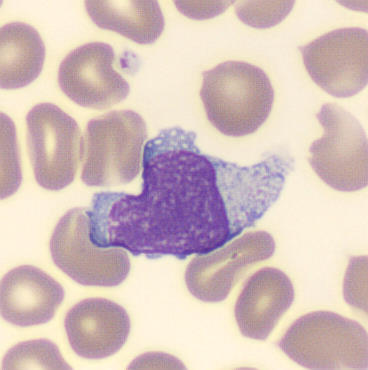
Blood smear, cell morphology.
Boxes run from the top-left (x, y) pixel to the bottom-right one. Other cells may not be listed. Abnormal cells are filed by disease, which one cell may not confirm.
Hyperbasophilic/activated lymphocyte: (90, 123) to (288, 261)